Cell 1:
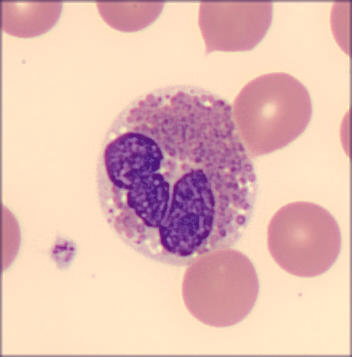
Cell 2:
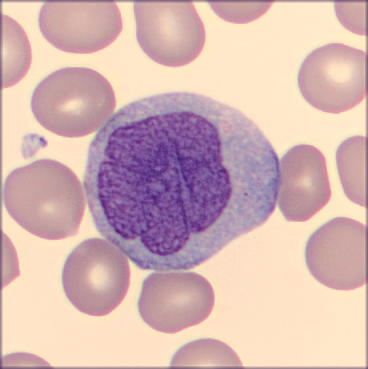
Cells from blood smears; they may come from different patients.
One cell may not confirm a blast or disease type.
Cell 1: eosinophil
Cell 2: monoblast